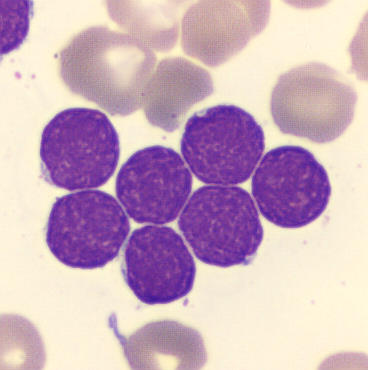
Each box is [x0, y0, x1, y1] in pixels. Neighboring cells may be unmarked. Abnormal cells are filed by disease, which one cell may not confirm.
Stained blood film.
7 cells are marked: follicular lymphoma cell (7).
Follicular lymphoma cell: [38, 106, 120, 189]
Follicular lymphoma cell: [43, 189, 128, 268]
Follicular lymphoma cell: [114, 144, 193, 224]
Follicular lymphoma cell: [121, 224, 197, 306]
Follicular lymphoma cell: [177, 183, 264, 268]
Follicular lymphoma cell: [180, 102, 265, 184]
Follicular lymphoma cell: [251, 144, 333, 227]